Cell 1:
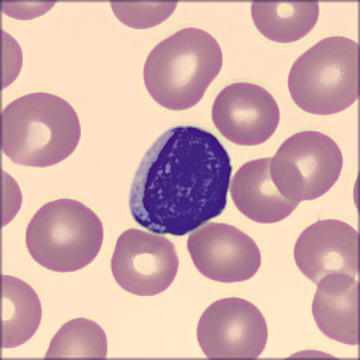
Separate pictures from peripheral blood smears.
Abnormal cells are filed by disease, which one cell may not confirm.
Chronic lymphocytic leukemia cell.
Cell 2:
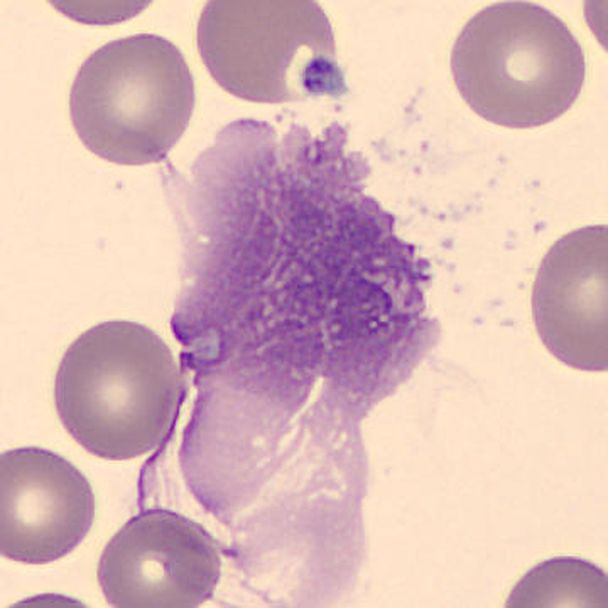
Lysed cell.
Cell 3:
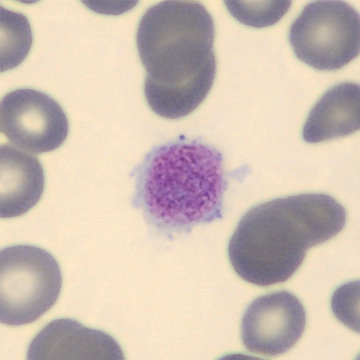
Giant platelet.